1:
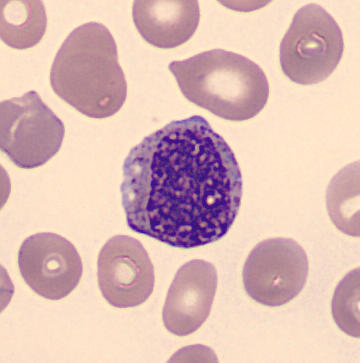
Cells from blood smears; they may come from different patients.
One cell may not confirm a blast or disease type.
Myelocyte.
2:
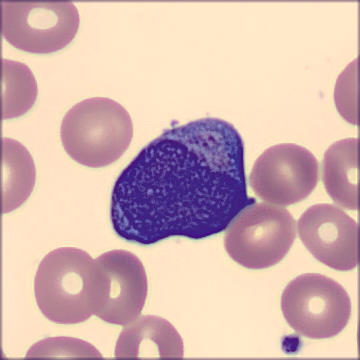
Acute promyelocytic leukemia (AML-M3) cell.